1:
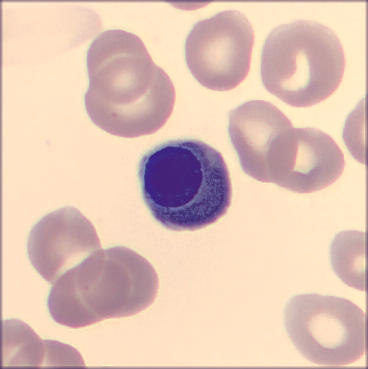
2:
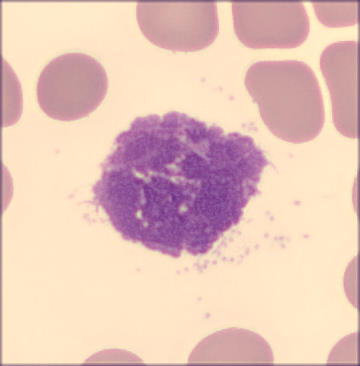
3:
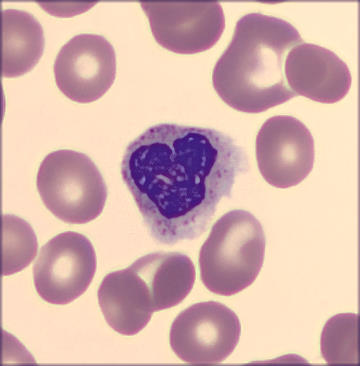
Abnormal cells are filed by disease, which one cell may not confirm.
Separate pictures from peripheral blood smears.
1: erythroblast
2: lysed cell
3: neutrophil